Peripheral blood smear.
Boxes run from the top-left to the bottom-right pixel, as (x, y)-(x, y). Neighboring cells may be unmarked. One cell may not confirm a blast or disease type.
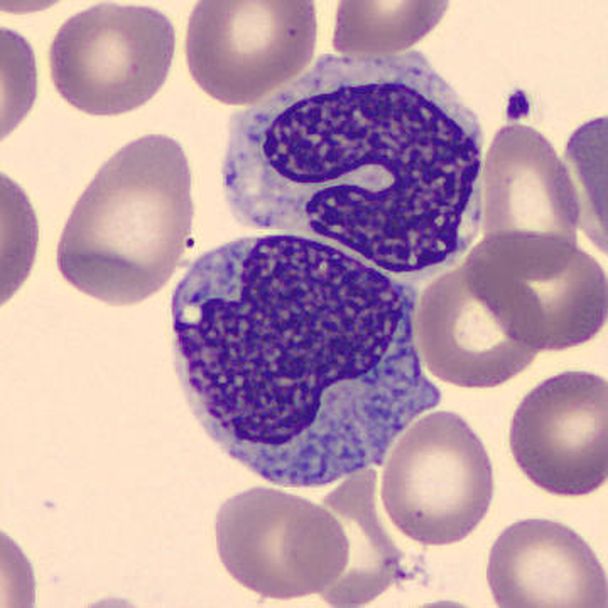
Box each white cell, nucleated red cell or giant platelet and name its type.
Monocyte: (168, 228)-(438, 488)
Monocyte: (224, 47)-(488, 281)